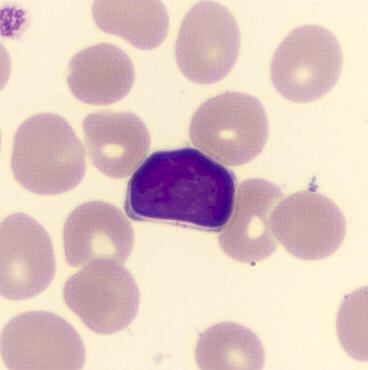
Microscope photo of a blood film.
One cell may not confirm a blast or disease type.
Follicular lymphoma cell.